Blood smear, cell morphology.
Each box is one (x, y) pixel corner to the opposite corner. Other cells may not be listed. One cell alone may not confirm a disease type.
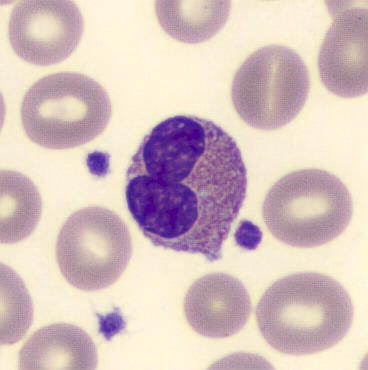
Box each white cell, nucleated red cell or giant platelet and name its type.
Eosinophil: (123, 112) to (249, 259)